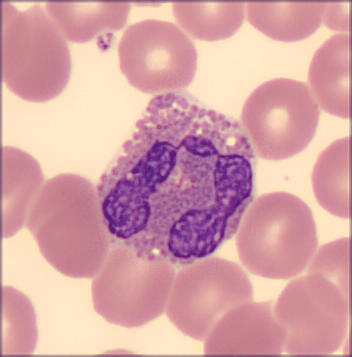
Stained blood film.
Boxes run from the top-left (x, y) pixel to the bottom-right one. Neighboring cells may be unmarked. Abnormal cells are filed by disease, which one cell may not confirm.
(96, 91) to (258, 266): eosinophil